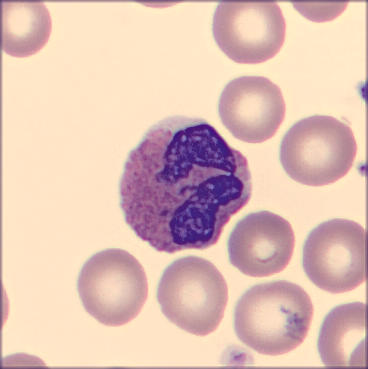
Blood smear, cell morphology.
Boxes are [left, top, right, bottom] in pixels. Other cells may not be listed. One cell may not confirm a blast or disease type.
[117, 114, 252, 256]: eosinophil